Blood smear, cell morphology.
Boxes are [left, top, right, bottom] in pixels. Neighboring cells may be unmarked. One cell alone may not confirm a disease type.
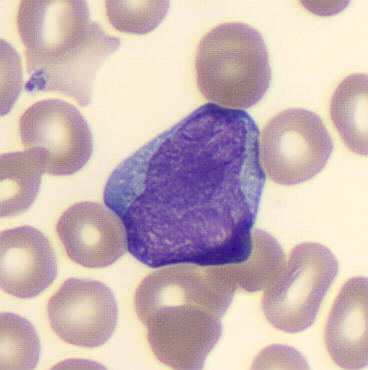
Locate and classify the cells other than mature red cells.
Undifferentiated blast: [101, 99, 271, 270]